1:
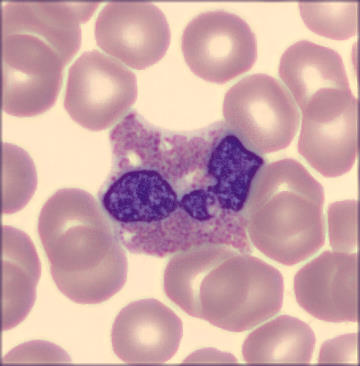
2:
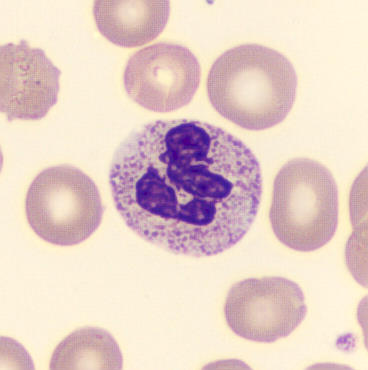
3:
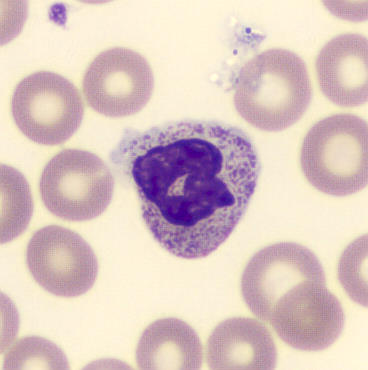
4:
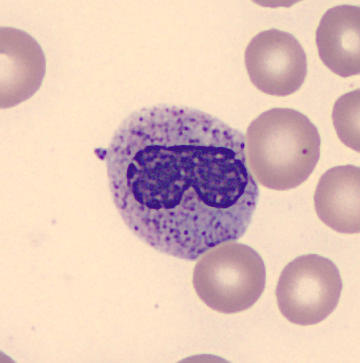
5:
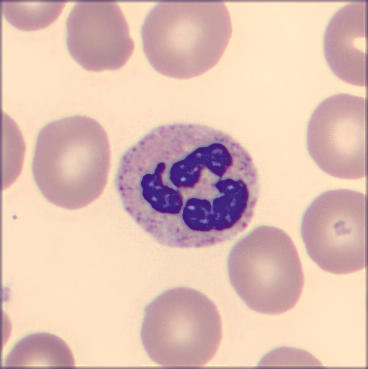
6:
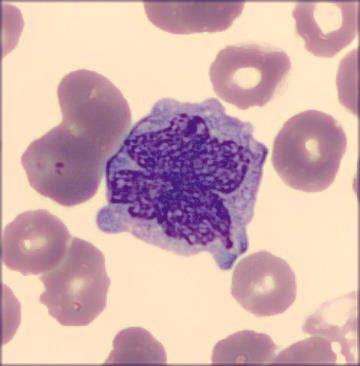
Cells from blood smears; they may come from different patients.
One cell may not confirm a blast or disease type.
1: eosinophil
2: neutrophil
3: neutrophil
4: metamyelocyte
5: neutrophil
6: monocyte